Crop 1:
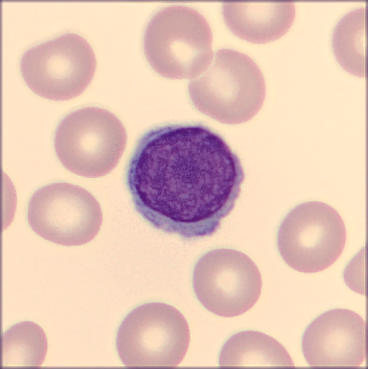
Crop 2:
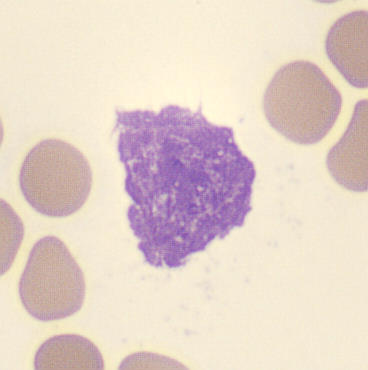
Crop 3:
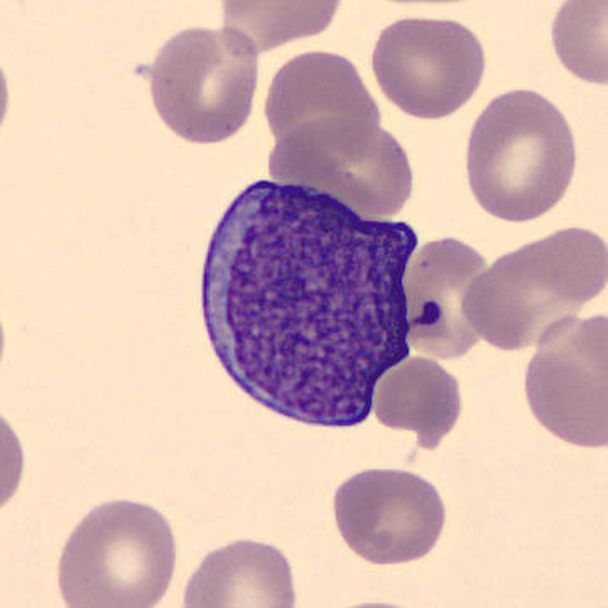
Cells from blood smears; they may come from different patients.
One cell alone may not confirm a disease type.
Crop 1: marginal zone lymphoma cell
Crop 2: lysed cell
Crop 3: myeloblast